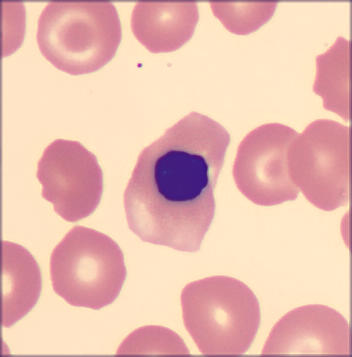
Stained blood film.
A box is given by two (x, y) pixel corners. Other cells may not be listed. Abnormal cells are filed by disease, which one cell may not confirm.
Erythroblast: (123, 113)-(228, 251)